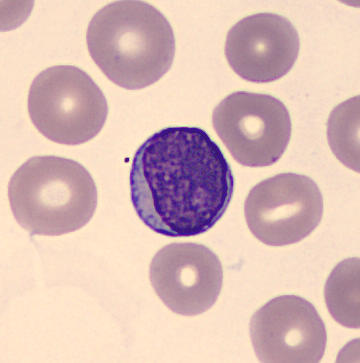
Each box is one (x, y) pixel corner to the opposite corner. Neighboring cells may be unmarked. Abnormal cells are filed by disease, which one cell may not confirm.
Microscope photo of a blood film.
(128, 123) to (233, 238): chronic lymphocytic leukemia cell